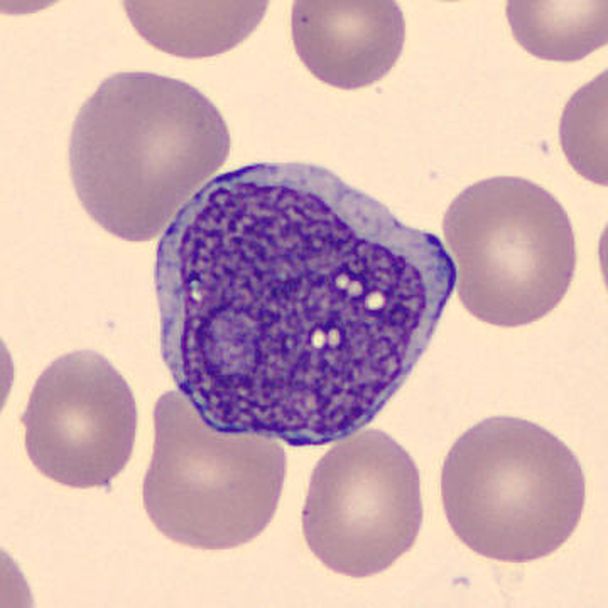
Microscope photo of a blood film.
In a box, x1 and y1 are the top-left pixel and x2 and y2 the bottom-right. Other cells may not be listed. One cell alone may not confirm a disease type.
Myeloblast: x1=151 y1=161 x2=449 y2=453